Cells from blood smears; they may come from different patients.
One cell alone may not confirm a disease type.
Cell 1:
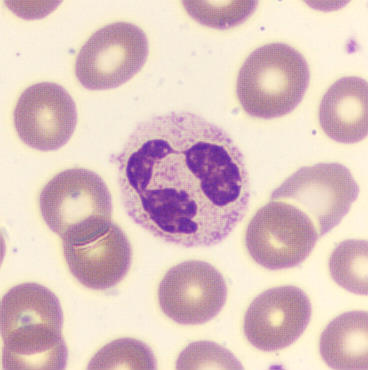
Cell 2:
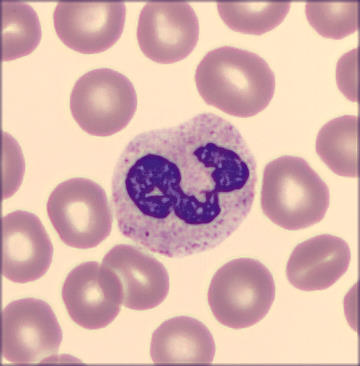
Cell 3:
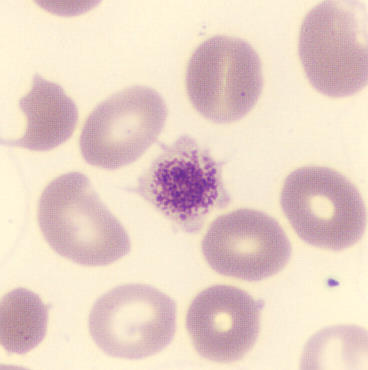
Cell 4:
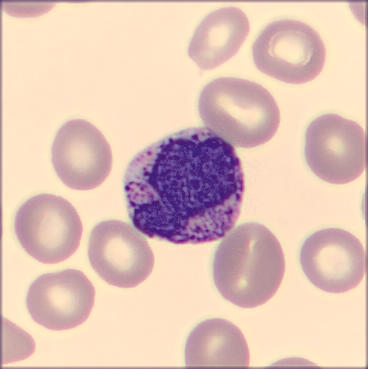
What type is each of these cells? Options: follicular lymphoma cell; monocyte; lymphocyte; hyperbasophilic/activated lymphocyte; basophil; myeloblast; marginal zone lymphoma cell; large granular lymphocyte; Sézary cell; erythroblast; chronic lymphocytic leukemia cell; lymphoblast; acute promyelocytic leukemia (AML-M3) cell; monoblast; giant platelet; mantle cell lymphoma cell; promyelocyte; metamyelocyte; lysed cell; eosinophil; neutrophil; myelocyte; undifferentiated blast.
Cell 1: neutrophil
Cell 2: neutrophil
Cell 3: giant platelet
Cell 4: basophil